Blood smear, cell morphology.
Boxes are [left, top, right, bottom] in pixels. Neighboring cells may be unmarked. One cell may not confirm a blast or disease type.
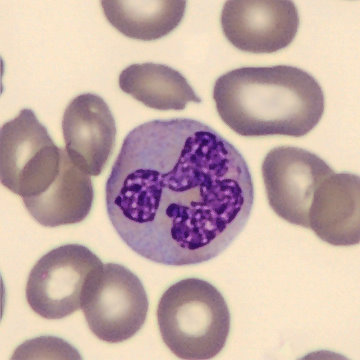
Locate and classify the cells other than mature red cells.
Neutrophil: [102, 115, 256, 268]